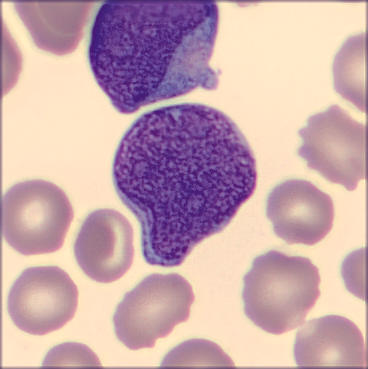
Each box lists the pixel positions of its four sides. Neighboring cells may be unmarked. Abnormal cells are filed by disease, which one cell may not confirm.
Microscope photo of a blood film.
Myeloblast: left=66, top=0, right=243, bottom=87
Myeloblast: left=111, top=102, right=258, bottom=267